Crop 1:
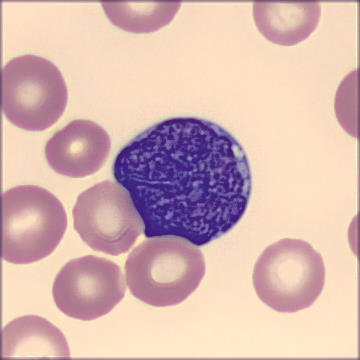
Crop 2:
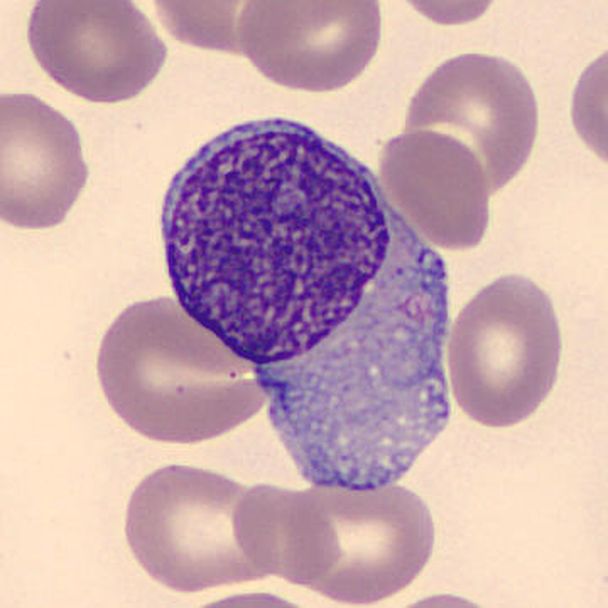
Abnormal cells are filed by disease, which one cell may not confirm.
Cells from blood smears; they may come from different patients.
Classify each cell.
Crop 1: undifferentiated blast
Crop 2: monoblast